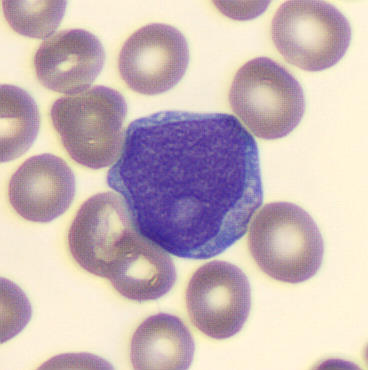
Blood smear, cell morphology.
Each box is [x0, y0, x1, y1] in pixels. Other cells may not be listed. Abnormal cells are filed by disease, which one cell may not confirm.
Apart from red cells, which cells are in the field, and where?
Myeloblast: [106, 103, 268, 260]
Myeloblast: [291, 355, 367, 369]